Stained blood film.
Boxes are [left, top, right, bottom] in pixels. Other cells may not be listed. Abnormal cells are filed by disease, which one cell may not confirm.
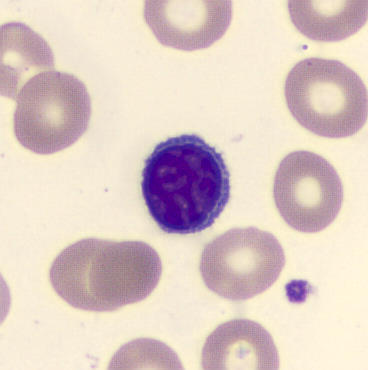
Lymphocyte: [139, 131, 232, 236]